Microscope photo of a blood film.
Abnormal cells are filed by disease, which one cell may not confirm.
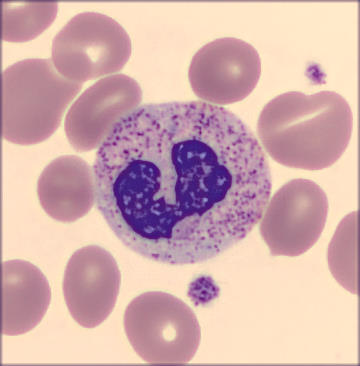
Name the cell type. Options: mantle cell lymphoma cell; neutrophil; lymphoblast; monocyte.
This is a neutrophil.